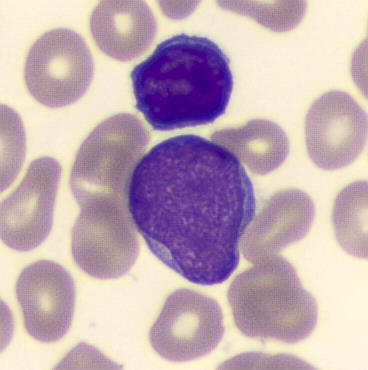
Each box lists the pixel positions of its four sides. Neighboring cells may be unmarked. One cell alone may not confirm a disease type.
Microscope photo of a blood film.
Lymphocyte: left=119, top=37, right=230, bottom=119
Undifferentiated blast: left=124, top=134, right=257, bottom=286